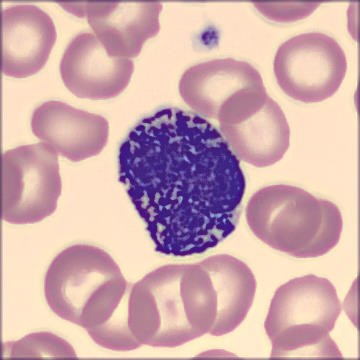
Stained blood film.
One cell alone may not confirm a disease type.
Classified as a basophil.